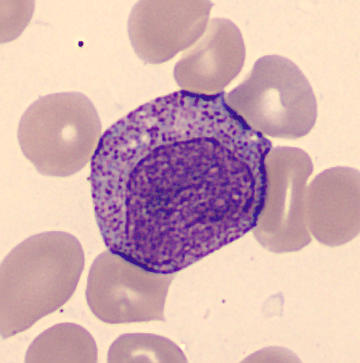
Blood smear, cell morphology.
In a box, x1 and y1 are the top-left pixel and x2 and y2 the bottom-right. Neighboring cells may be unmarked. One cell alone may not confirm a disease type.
Promyelocyte: x1=87 y1=86 x2=267 y2=279